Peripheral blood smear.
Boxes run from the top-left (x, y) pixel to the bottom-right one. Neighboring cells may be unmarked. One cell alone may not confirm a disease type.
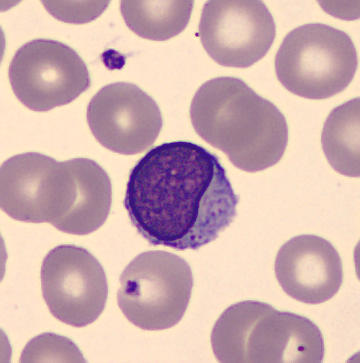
Large granular lymphocyte: (124, 139) to (237, 252)